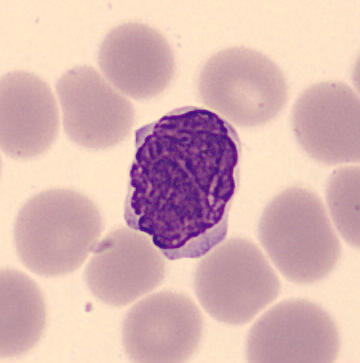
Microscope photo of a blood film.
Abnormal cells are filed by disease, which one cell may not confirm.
Sézary cell.